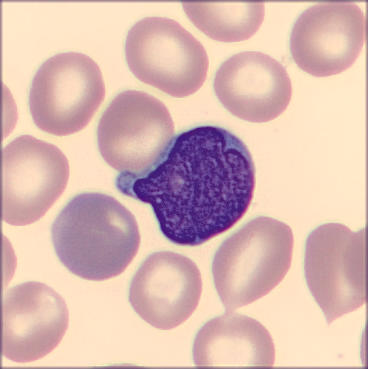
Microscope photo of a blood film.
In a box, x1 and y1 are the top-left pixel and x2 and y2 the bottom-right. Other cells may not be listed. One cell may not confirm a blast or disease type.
Lymphoblast: x1=124 y1=122 x2=258 y2=247